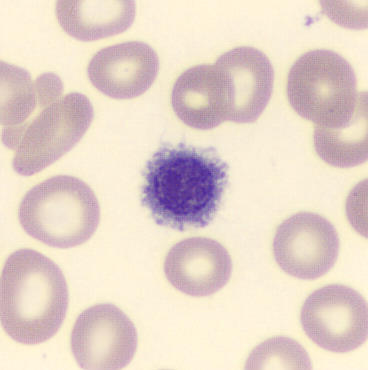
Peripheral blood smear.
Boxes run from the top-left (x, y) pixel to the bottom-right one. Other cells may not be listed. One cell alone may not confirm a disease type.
Giant platelet: (138, 141) to (230, 234)